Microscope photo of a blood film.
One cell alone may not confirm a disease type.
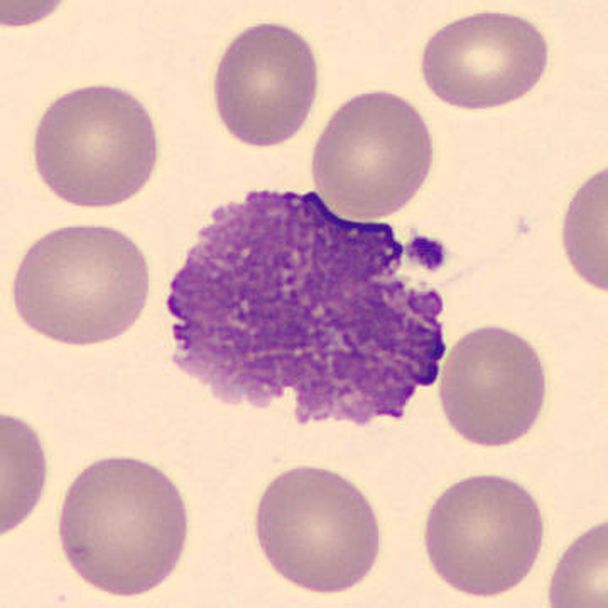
This is a lysed cell.